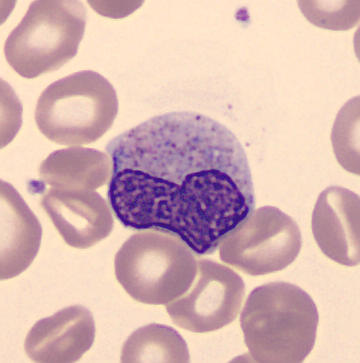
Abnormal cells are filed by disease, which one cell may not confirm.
Peripheral blood smear.
Metamyelocyte.